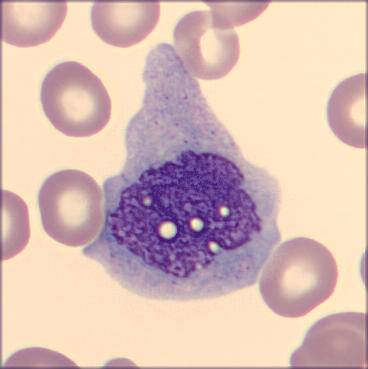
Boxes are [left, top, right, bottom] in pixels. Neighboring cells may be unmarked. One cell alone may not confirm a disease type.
Stained blood film.
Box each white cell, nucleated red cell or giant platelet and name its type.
Monocyte: [89, 51, 279, 305]